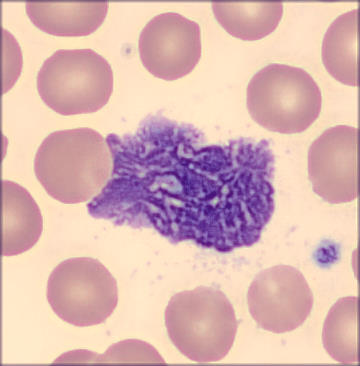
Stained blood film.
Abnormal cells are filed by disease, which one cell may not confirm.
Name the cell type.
Lysed cell.